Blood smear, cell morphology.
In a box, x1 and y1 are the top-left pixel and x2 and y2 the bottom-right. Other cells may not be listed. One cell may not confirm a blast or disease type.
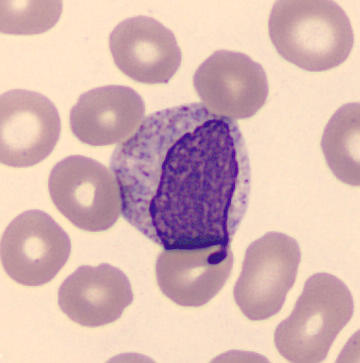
Myelocyte: x1=110 y1=99 x2=251 y2=255